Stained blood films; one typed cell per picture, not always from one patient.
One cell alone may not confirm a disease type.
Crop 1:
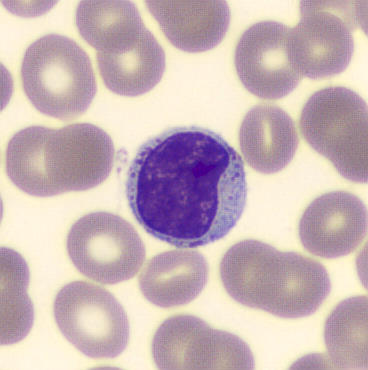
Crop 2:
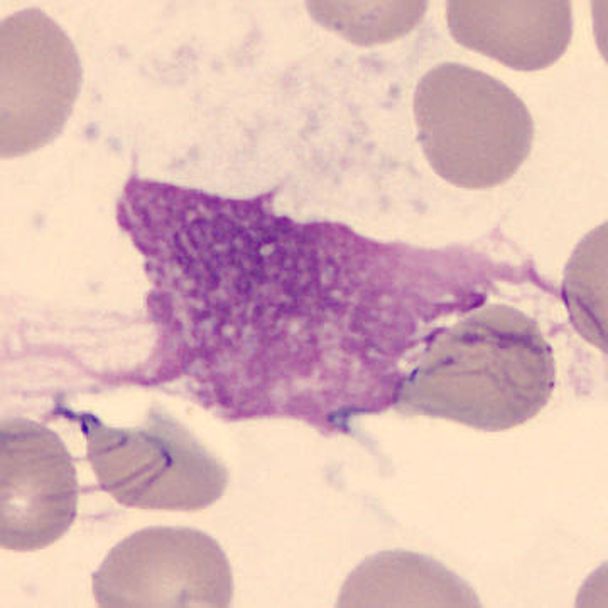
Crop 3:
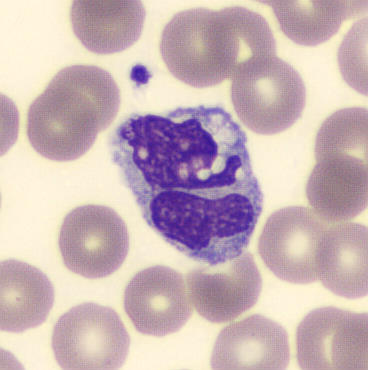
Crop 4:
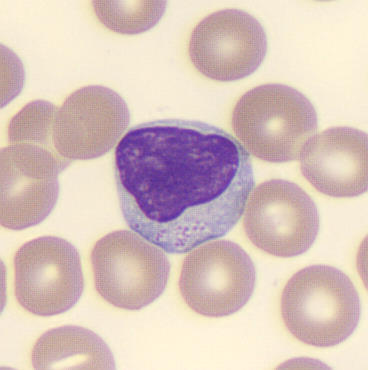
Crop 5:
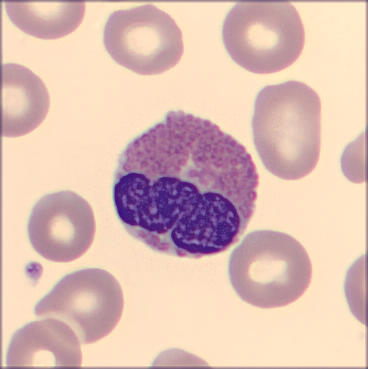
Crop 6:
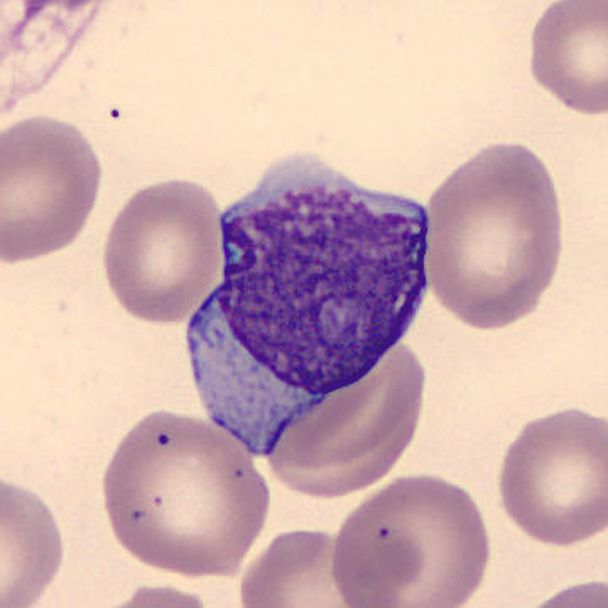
Crop 1: large granular lymphocyte
Crop 2: lysed cell
Crop 3: monocyte
Crop 4: large granular lymphocyte
Crop 5: eosinophil
Crop 6: myeloblast